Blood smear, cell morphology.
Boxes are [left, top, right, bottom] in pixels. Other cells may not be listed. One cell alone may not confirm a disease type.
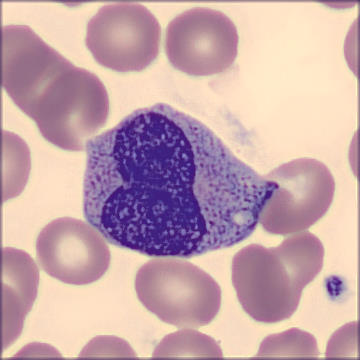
[83, 102, 264, 259]: acute promyelocytic leukemia (AML-M3) cell